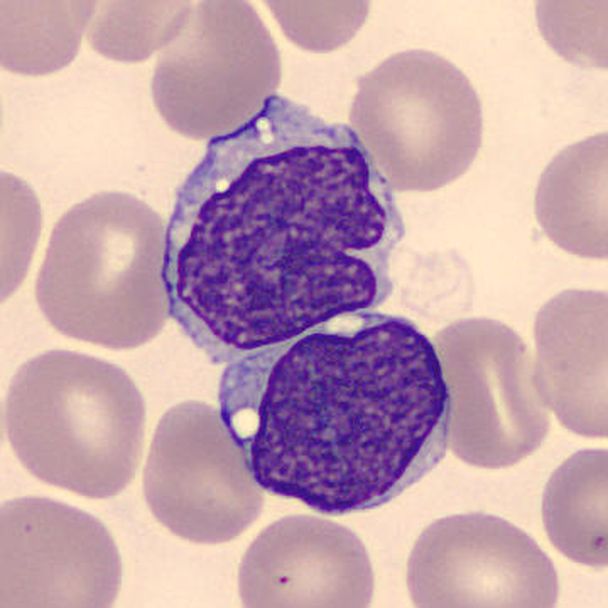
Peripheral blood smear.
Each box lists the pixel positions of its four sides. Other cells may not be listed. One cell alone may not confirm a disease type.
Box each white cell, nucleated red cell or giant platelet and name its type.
Marginal zone lymphoma cell: left=158, top=86, right=412, bottom=416
Marginal zone lymphoma cell: left=220, top=312, right=456, bottom=515